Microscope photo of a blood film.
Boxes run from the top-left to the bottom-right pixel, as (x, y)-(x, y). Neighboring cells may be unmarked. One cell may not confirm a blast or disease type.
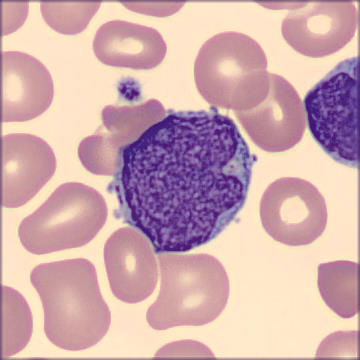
Undifferentiated blast: (112, 103)-(253, 252)